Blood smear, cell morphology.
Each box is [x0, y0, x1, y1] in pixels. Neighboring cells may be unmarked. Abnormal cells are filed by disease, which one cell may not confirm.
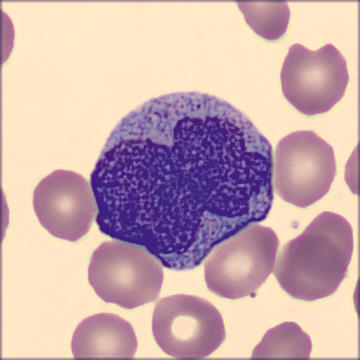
[88, 88, 275, 273]: acute promyelocytic leukemia (AML-M3) cell